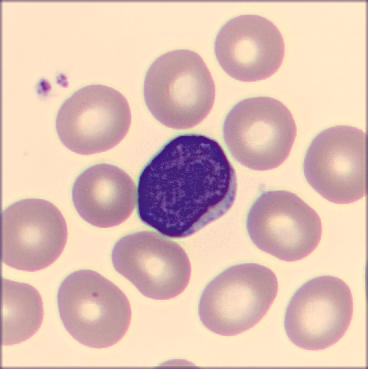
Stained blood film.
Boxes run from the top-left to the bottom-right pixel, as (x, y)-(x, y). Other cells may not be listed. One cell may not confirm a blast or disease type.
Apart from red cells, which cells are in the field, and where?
Chronic lymphocytic leukemia cell: (133, 132)-(237, 239)